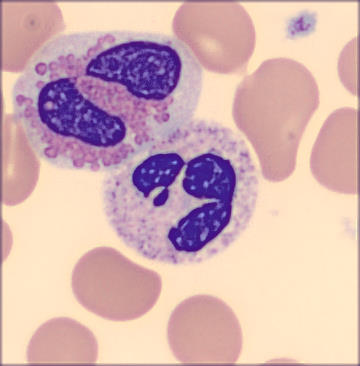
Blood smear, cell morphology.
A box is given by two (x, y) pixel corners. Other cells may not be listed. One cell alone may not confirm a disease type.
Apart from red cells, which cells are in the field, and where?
Eosinophil: (12, 27)-(200, 176)
Neutrophil: (100, 118)-(259, 268)